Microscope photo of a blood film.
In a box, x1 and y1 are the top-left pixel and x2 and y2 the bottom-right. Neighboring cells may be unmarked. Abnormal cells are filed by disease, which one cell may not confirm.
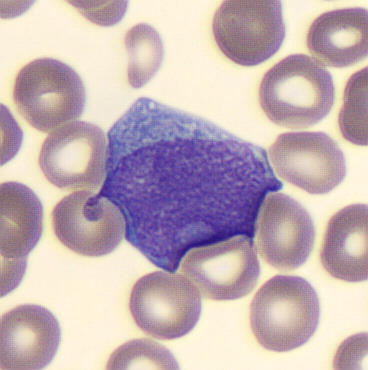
Myeloblast: x1=93 y1=92 x2=285 y2=275